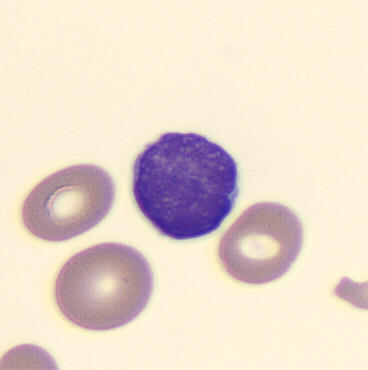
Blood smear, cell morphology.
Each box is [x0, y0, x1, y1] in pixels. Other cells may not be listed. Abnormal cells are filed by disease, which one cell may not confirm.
Lymphocyte: [129, 127, 242, 241]